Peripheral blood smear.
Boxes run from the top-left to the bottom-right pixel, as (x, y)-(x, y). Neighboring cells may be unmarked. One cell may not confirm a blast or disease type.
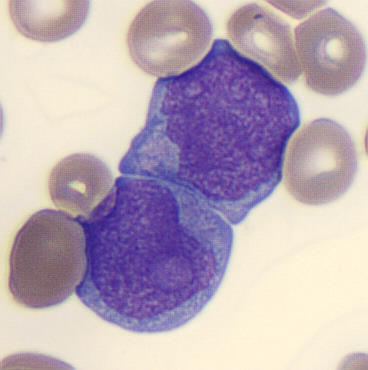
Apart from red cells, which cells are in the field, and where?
Myeloblast: (72, 179)-(232, 336)
Myeloblast: (98, 38)-(302, 326)